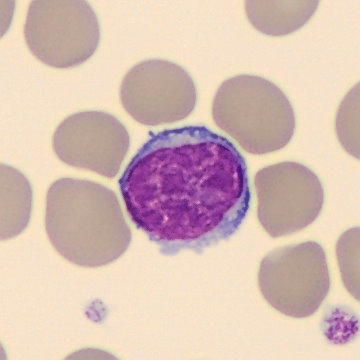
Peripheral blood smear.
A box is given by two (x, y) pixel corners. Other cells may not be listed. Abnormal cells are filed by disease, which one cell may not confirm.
Chronic lymphocytic leukemia cell: (118, 120)-(253, 257)